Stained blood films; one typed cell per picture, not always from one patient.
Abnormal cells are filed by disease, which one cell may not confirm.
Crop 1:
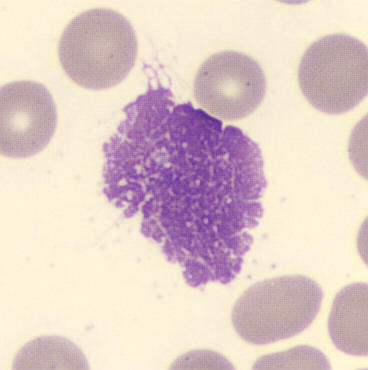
Lysed cell.
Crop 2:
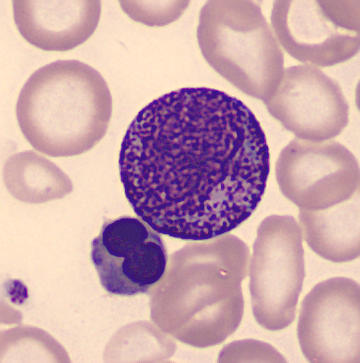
Promyelocyte.
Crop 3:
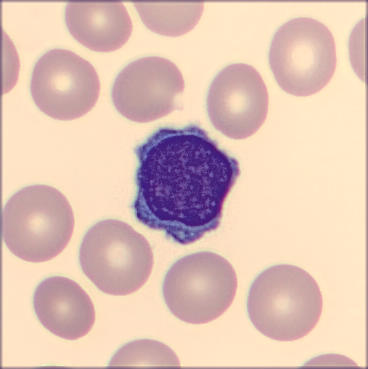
Lymphocyte.
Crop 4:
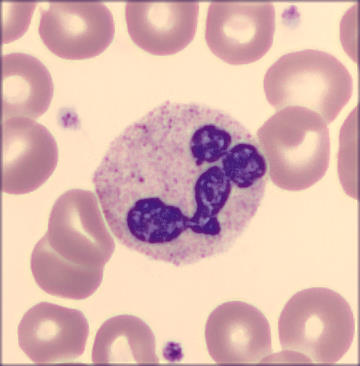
Neutrophil.